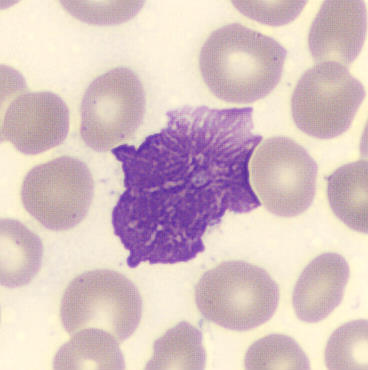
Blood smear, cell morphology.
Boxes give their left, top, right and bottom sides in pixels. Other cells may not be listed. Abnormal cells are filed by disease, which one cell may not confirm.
left=109, top=103, right=263, bottom=268: lysed cell